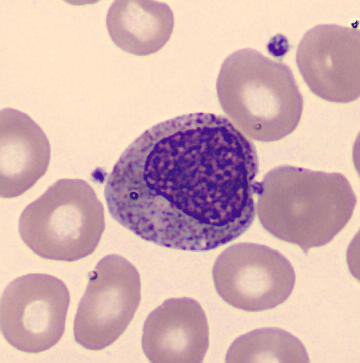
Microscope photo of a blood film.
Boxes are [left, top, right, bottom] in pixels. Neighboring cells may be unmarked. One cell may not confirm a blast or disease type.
[103, 110, 259, 255]: myelocyte